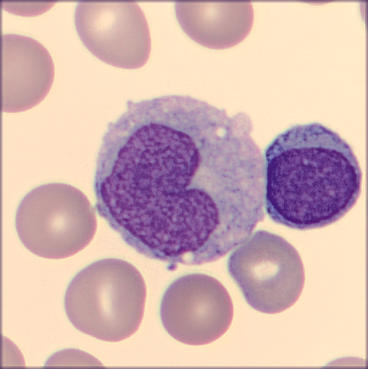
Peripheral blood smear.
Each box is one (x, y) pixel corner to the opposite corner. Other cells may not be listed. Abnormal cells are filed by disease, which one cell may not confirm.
Monocyte: (92, 92) to (265, 268)
Lymphocyte: (258, 121) to (352, 239)